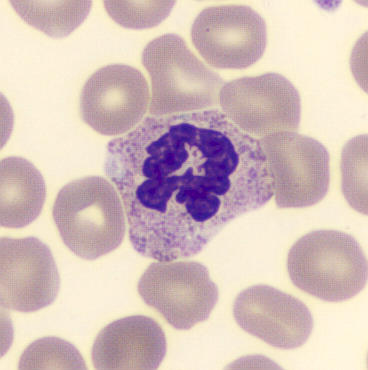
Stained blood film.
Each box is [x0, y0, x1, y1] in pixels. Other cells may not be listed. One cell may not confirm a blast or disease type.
Neutrophil: [103, 103, 273, 263]